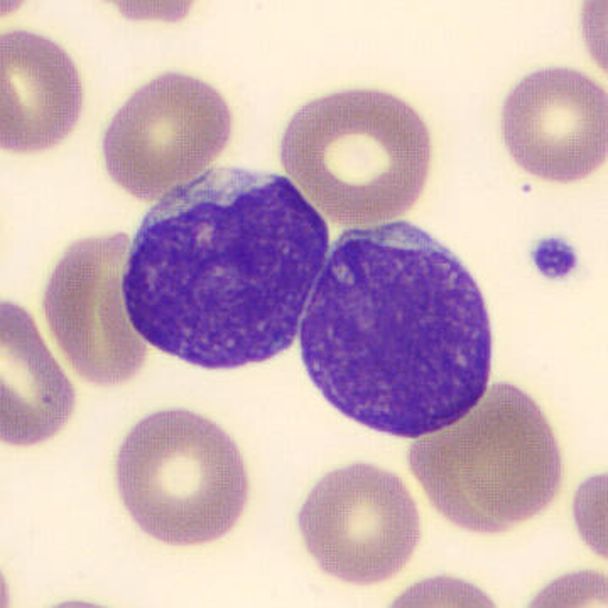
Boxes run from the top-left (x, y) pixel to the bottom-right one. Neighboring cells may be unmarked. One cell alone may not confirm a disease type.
Microscope photo of a blood film.
(117, 159) to (330, 372): myeloblast
(299, 213) to (495, 440): myeloblast